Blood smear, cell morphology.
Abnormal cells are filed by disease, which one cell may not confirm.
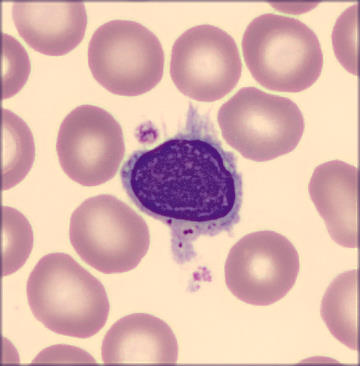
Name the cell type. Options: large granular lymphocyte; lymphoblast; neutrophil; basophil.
Large granular lymphocyte.